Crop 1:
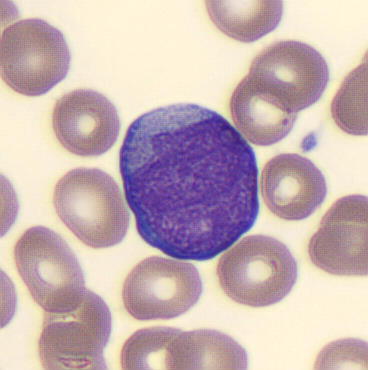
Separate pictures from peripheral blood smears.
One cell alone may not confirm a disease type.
Myeloblast.
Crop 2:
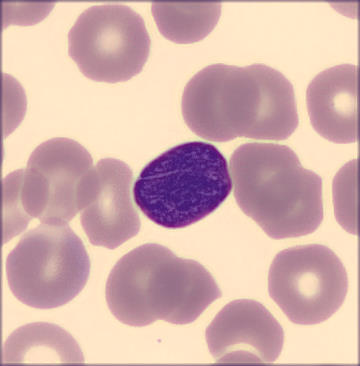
Follicular lymphoma cell.
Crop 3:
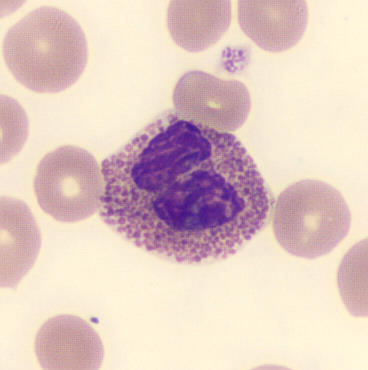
Eosinophil.